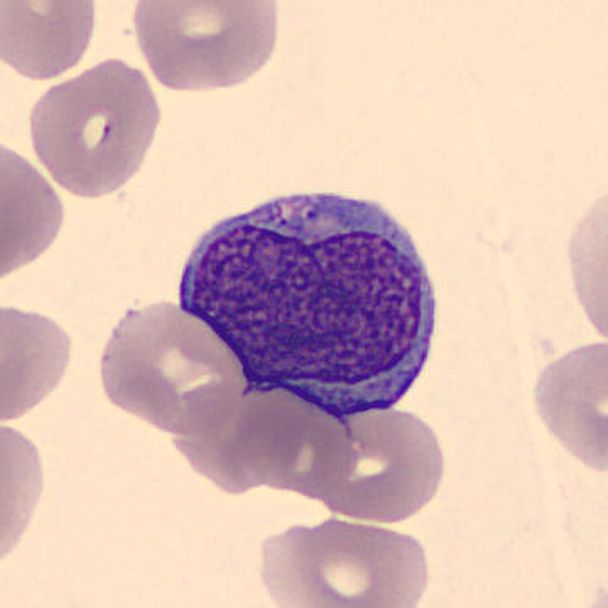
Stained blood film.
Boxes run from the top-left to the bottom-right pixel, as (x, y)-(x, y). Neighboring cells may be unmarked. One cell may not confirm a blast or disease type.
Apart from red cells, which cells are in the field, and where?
Myeloblast: (179, 189)-(441, 416)